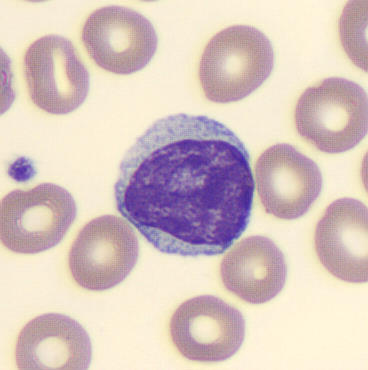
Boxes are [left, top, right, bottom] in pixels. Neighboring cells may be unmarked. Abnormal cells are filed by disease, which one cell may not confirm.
Stained blood film.
[113, 109, 258, 259]: chronic lymphocytic leukemia cell